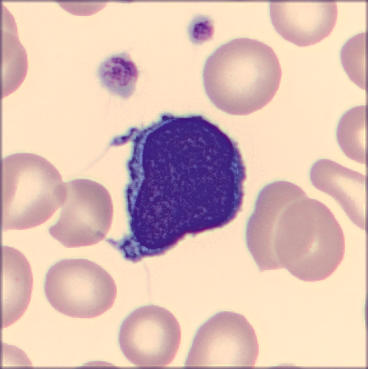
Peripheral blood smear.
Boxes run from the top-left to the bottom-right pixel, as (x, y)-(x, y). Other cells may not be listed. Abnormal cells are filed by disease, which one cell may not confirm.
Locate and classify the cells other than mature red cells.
Sézary cell: (122, 111)-(247, 255)